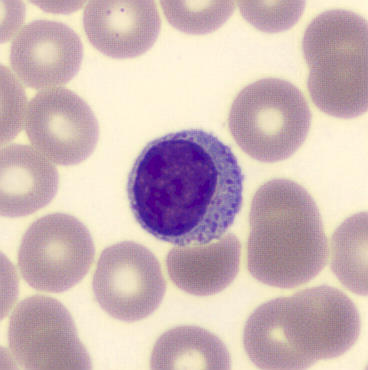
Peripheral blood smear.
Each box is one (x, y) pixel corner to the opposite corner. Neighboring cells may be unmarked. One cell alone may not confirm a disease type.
Large granular lymphocyte: (126, 126) to (245, 247)